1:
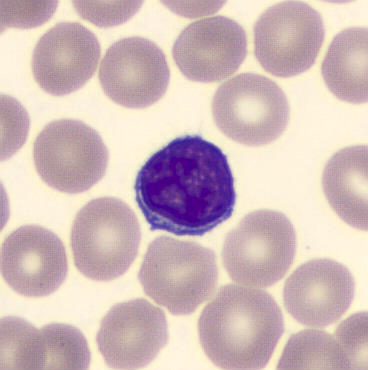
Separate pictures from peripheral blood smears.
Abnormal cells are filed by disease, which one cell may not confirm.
Lymphocyte.
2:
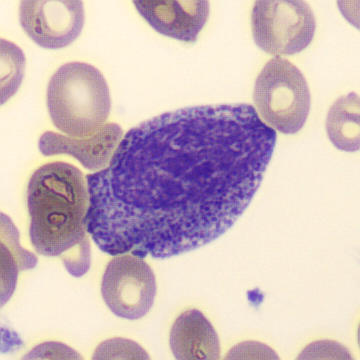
Promyelocyte.